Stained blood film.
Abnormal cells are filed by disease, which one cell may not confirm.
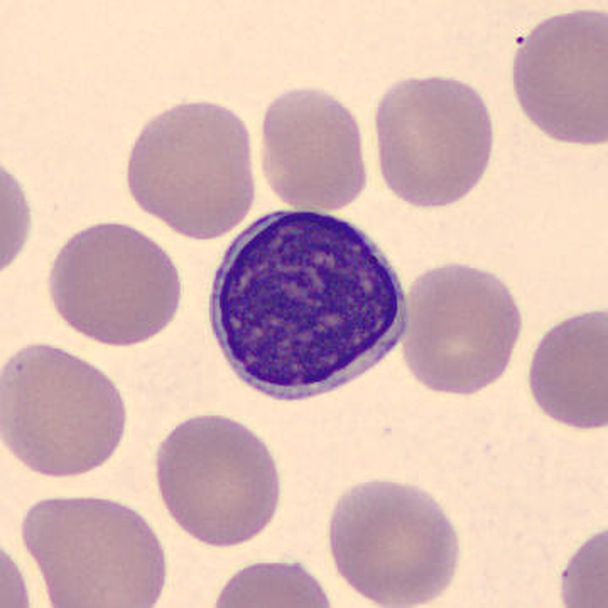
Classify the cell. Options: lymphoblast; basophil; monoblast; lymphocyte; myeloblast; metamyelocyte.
This is a lymphocyte.